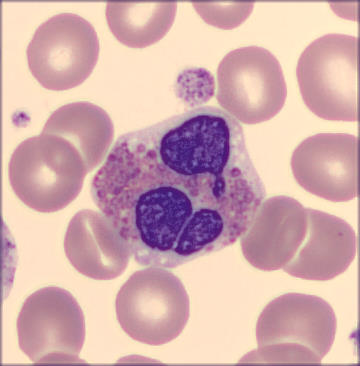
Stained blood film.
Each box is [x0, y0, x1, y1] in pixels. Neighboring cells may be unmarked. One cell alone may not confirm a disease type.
[89, 107, 263, 270]: eosinophil